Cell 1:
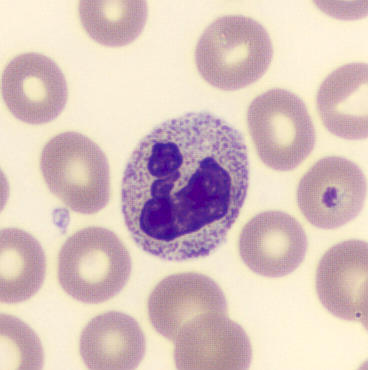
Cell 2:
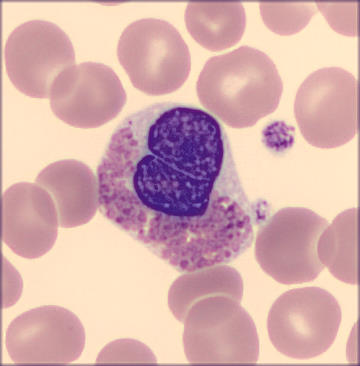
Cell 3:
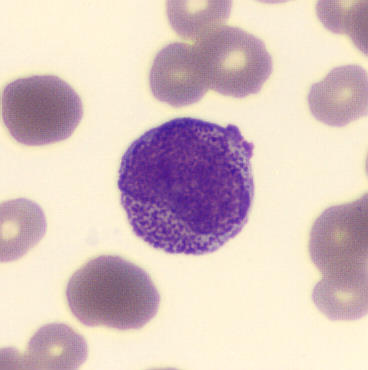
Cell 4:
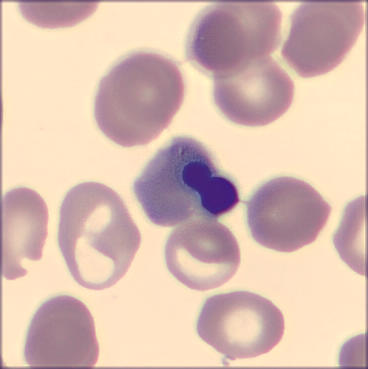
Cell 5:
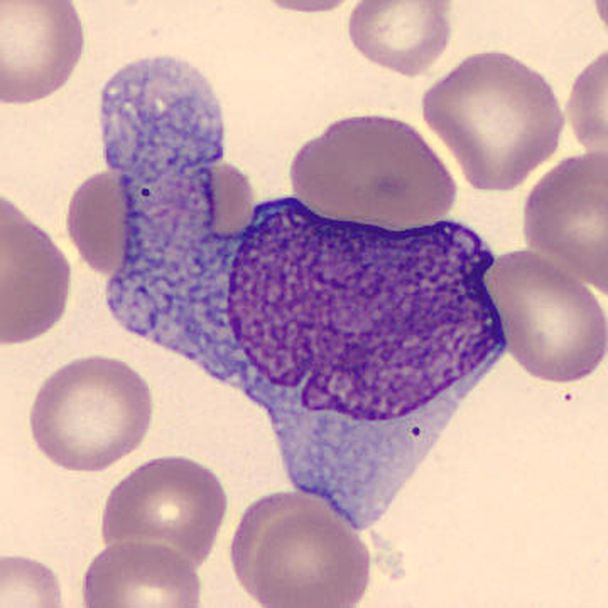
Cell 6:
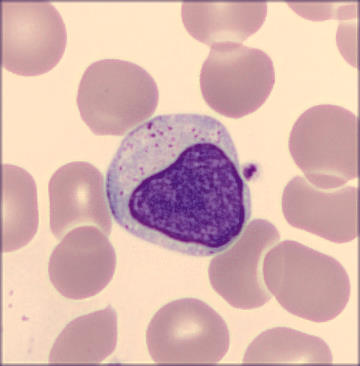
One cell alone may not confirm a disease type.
Cells from blood smears; they may come from different patients.
Cell 1: neutrophil
Cell 2: eosinophil
Cell 3: acute promyelocytic leukemia (AML-M3) cell
Cell 4: erythroblast
Cell 5: myeloblast
Cell 6: large granular lymphocyte